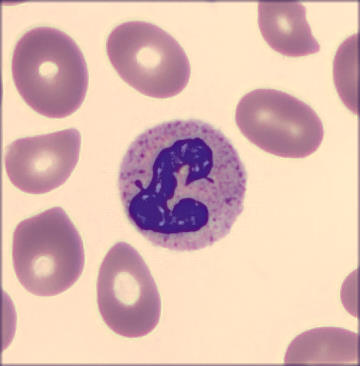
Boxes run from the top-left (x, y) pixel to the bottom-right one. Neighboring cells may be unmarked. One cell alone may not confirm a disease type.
Peripheral blood smear.
Neutrophil: (116, 117) to (248, 254)